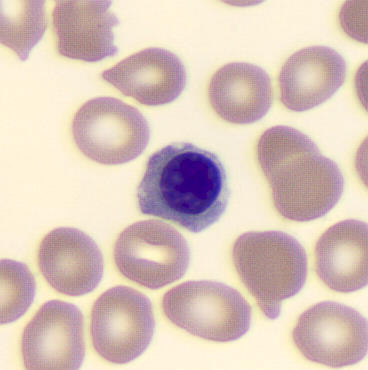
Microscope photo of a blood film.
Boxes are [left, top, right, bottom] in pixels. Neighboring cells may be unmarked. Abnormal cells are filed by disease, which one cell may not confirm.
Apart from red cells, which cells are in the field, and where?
Erythroblast: [135, 138, 231, 232]